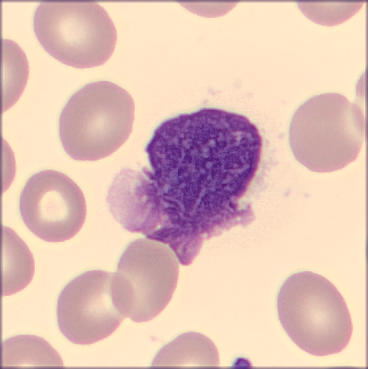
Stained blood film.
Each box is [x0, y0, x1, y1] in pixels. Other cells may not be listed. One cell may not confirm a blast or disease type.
Lysed cell: [124, 106, 263, 266]